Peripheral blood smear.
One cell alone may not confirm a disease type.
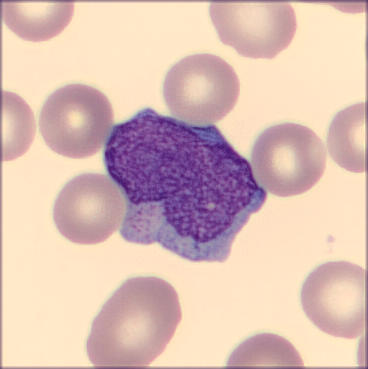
Classified as a myeloblast.